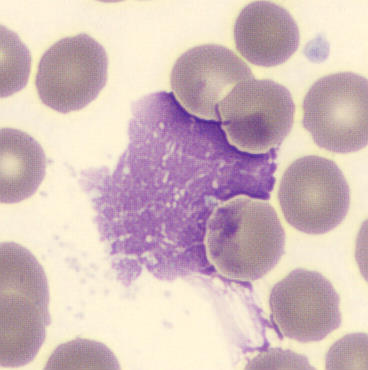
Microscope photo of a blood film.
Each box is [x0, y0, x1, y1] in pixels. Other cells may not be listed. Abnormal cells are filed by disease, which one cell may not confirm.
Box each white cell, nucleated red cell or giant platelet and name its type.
Lysed cell: [87, 92, 278, 287]